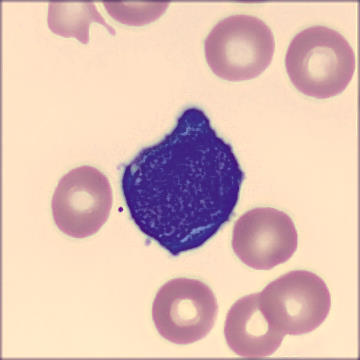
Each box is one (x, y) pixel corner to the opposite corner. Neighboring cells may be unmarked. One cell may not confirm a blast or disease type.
Microscope photo of a blood film.
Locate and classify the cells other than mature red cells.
Acute promyelocytic leukemia (AML-M3) cell: (120, 106) to (247, 257)